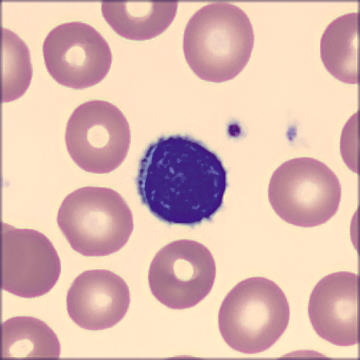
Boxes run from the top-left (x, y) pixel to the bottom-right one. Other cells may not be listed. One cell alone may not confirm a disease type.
Stained blood film.
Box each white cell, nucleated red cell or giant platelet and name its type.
Chronic lymphocytic leukemia cell: (136, 132) to (228, 226)